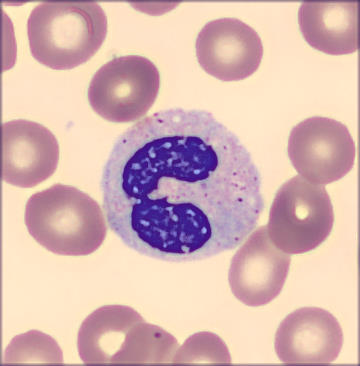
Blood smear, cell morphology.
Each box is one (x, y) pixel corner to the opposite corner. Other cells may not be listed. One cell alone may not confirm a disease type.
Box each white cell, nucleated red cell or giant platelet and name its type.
Neutrophil: (99, 106) to (262, 264)